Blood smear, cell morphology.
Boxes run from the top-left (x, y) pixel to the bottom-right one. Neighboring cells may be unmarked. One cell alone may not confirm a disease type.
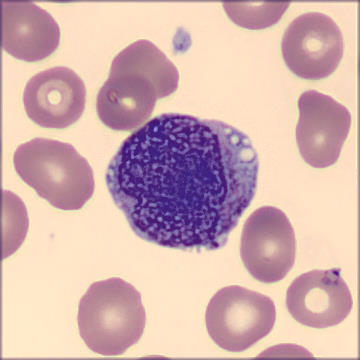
(104, 112) to (260, 254): acute promyelocytic leukemia (AML-M3) cell